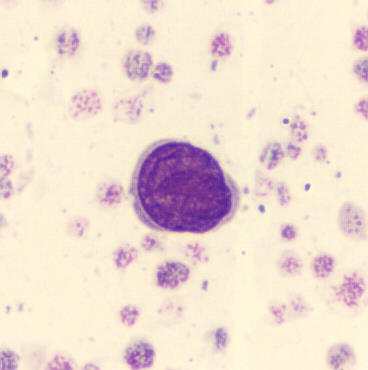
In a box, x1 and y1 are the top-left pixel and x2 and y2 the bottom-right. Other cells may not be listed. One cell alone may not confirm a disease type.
Microscope photo of a blood film.
x1=128 y1=137 x2=239 y2=235: Sézary cell